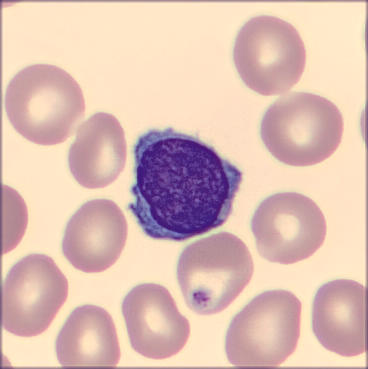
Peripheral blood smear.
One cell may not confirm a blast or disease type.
Chronic lymphocytic leukemia cell.